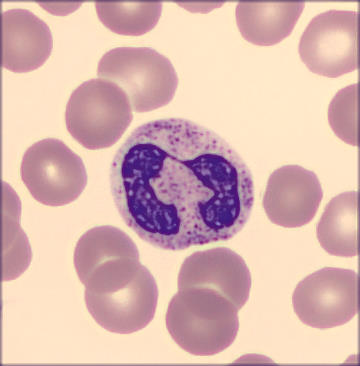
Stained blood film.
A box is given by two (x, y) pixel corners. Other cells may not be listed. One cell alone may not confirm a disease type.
Neutrophil: (109, 116)-(255, 253)